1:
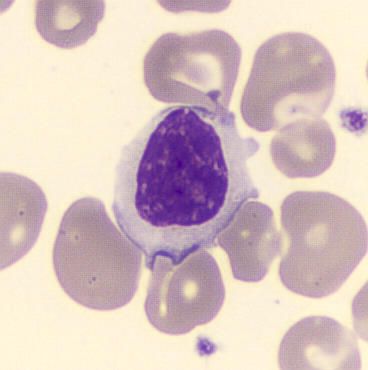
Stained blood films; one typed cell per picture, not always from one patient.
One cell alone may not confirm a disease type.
Hyperbasophilic/activated lymphocyte.
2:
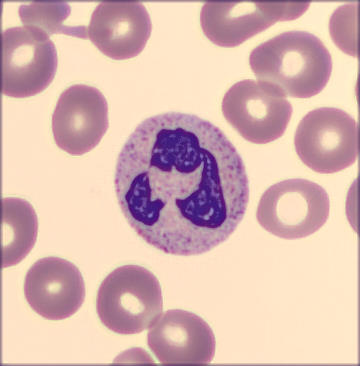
Neutrophil.